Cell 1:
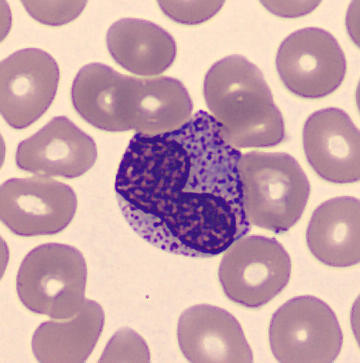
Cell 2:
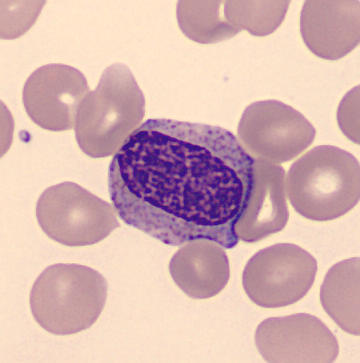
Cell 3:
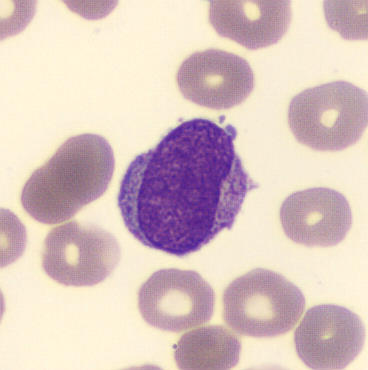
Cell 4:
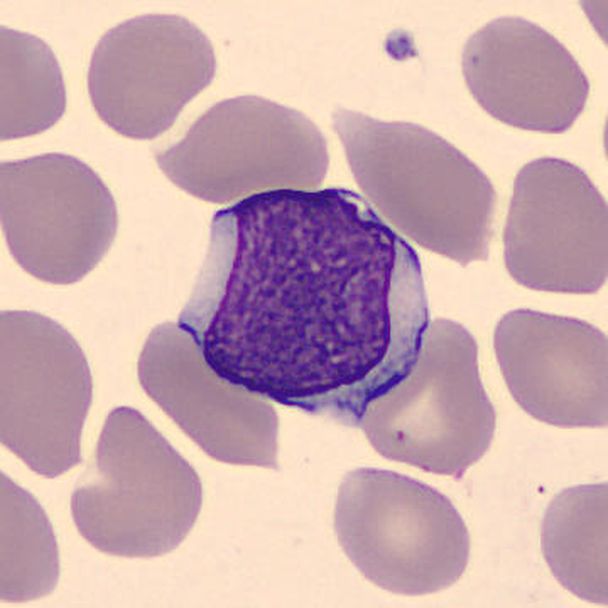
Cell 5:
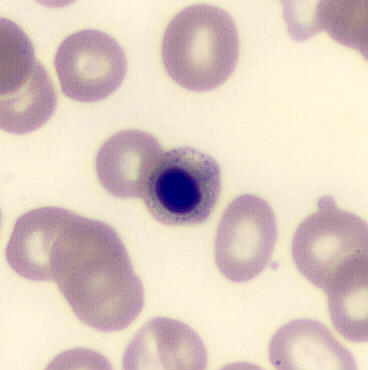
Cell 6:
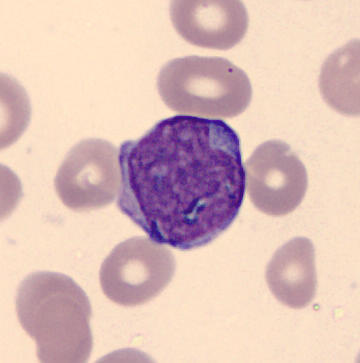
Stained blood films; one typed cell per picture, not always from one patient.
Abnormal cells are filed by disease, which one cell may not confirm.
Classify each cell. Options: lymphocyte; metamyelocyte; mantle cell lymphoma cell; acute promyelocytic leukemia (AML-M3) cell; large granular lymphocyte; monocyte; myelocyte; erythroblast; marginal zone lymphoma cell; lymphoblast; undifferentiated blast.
Cell 1: metamyelocyte
Cell 2: myelocyte
Cell 3: acute promyelocytic leukemia (AML-M3) cell
Cell 4: marginal zone lymphoma cell
Cell 5: erythroblast
Cell 6: lymphoblast